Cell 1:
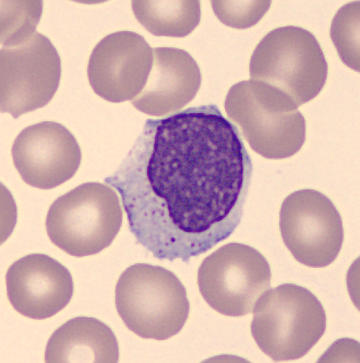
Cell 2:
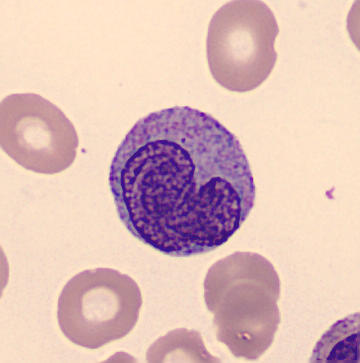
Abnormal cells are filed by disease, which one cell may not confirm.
Stained blood films; one typed cell per picture, not always from one patient.
Cell 1: large granular lymphocyte
Cell 2: monoblast